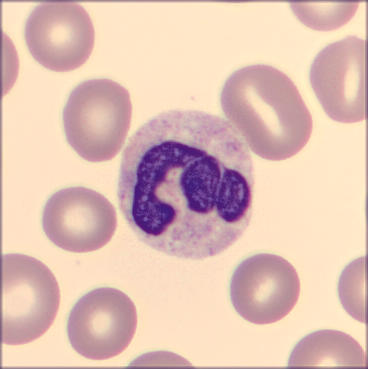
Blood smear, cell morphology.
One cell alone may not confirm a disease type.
Neutrophil.